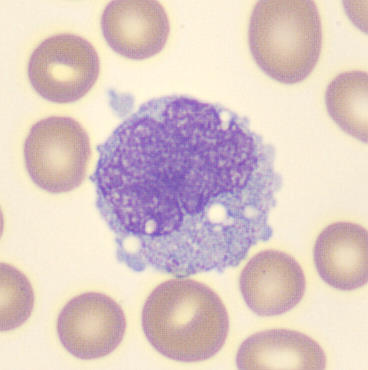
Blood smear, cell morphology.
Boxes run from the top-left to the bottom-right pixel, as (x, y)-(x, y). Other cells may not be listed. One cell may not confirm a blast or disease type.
Monocyte: (87, 88)-(284, 280)